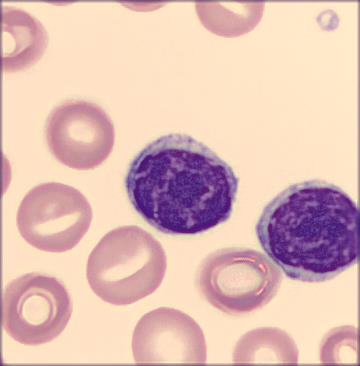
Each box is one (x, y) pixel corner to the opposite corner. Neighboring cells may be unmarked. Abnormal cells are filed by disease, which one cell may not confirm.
Stained blood film.
Chronic lymphocytic leukemia cell: (124, 131) to (238, 237)
Chronic lymphocytic leukemia cell: (257, 176) to (357, 284)